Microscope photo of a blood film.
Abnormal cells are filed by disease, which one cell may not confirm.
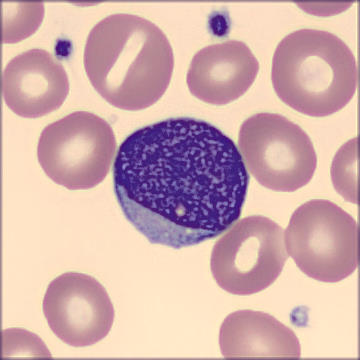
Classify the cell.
Undifferentiated blast.